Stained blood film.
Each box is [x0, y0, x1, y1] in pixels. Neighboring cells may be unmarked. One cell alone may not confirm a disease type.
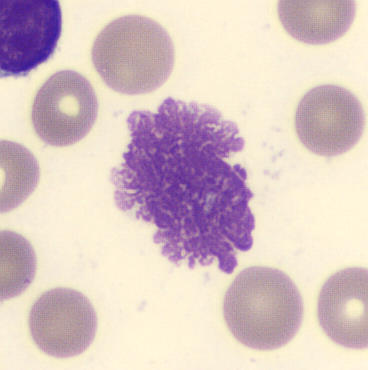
[107, 97, 256, 275]: lysed cell